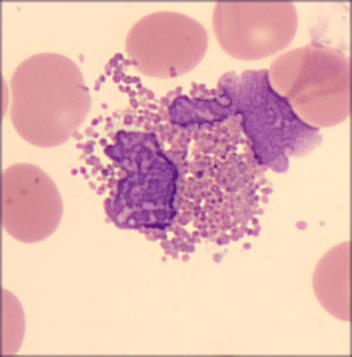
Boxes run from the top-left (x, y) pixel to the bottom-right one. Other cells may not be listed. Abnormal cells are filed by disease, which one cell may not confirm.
Peripheral blood smear.
(77, 66) to (318, 270): eosinophil